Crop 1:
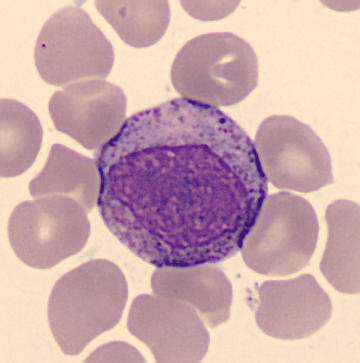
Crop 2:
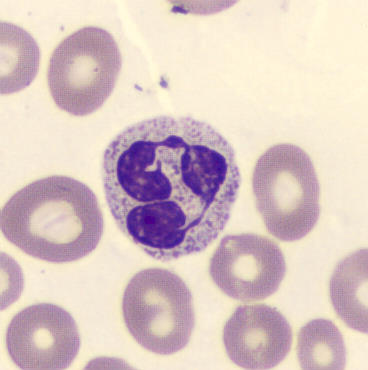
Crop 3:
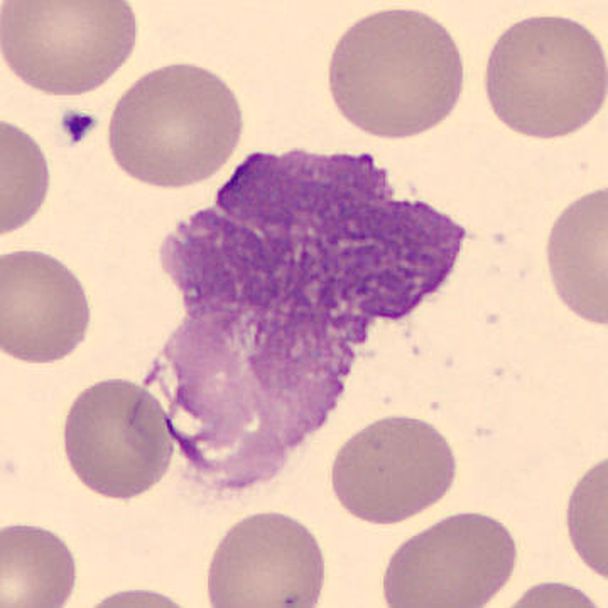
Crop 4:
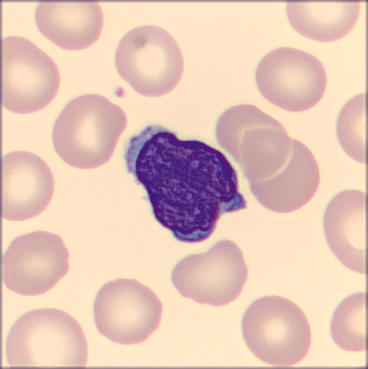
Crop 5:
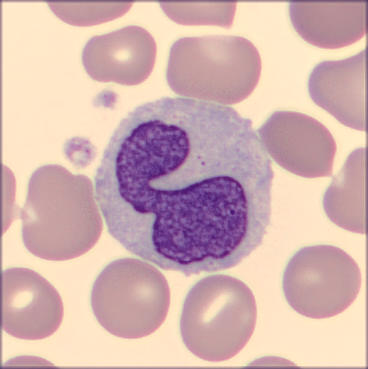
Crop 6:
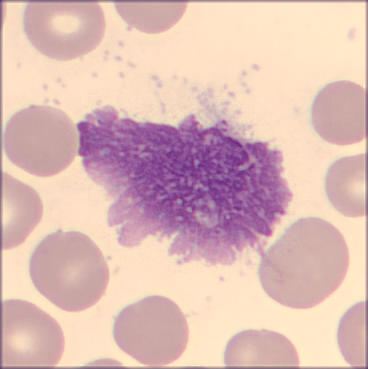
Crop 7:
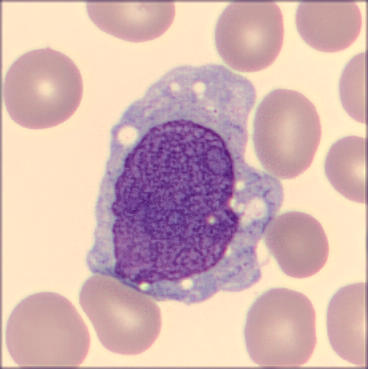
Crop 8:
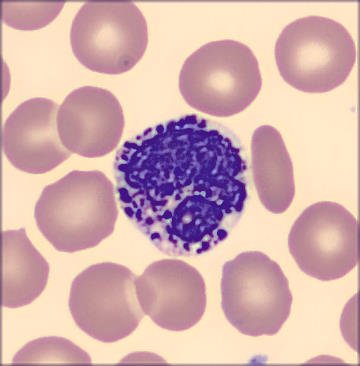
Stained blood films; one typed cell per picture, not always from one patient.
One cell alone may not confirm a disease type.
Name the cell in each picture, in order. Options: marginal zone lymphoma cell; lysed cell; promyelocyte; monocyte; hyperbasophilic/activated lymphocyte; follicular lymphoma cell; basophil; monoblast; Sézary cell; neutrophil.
Crop 1: promyelocyte
Crop 2: neutrophil
Crop 3: lysed cell
Crop 4: Sézary cell
Crop 5: monocyte
Crop 6: lysed cell
Crop 7: monoblast
Crop 8: basophil